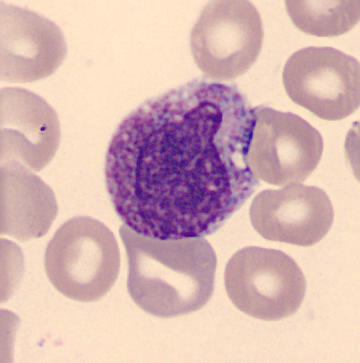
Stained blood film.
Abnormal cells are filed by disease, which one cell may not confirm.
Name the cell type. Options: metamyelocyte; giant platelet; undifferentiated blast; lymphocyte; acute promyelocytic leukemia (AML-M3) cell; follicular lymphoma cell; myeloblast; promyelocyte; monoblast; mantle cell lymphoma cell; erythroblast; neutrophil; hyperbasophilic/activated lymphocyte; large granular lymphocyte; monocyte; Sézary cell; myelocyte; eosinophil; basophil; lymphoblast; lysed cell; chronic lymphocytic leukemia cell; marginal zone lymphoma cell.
This is a myelocyte.